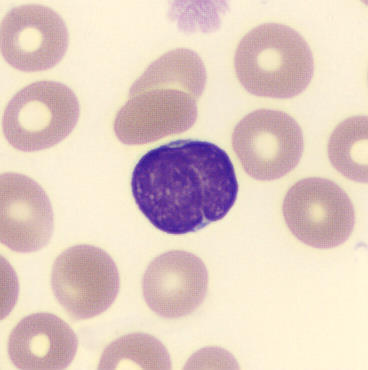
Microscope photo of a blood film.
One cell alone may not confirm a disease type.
Cell type: mantle cell lymphoma cell.